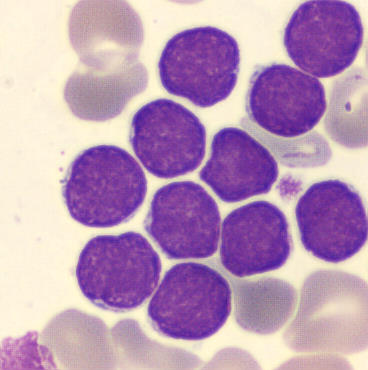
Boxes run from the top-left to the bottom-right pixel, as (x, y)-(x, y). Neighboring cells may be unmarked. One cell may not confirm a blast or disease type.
Blood smear, cell morphology.
(60, 141)-(149, 230): follicular lymphoma cell
(72, 229)-(162, 313): follicular lymphoma cell
(129, 98)-(206, 178): follicular lymphoma cell
(144, 169)-(212, 236): follicular lymphoma cell
(150, 248)-(230, 345): follicular lymphoma cell
(156, 23)-(241, 107): follicular lymphoma cell
(200, 126)-(279, 201): follicular lymphoma cell
(233, 200)-(281, 265): follicular lymphoma cell
(243, 61)-(325, 135): follicular lymphoma cell
(287, 0)-(355, 63): follicular lymphoma cell
(299, 171)-(343, 265): follicular lymphoma cell
11 cells are marked: follicular lymphoma cell (11).